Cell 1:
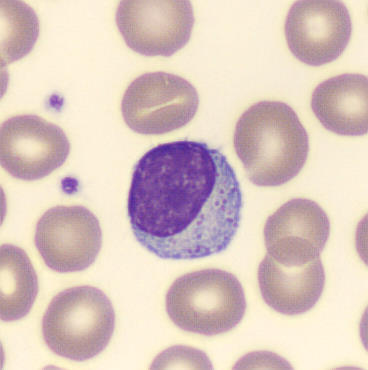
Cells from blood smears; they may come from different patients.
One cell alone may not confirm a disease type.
Large granular lymphocyte.
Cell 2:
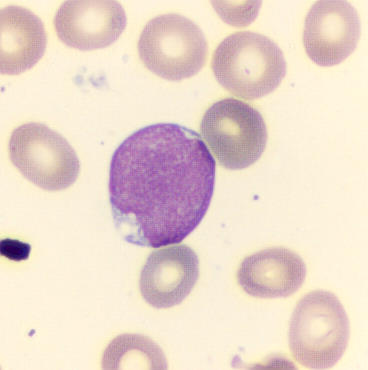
Lymphoblast.